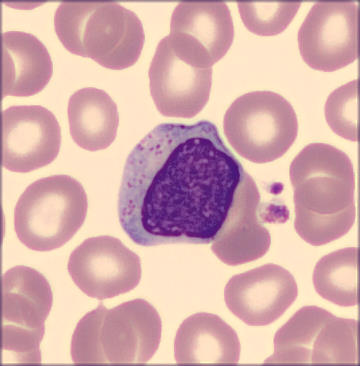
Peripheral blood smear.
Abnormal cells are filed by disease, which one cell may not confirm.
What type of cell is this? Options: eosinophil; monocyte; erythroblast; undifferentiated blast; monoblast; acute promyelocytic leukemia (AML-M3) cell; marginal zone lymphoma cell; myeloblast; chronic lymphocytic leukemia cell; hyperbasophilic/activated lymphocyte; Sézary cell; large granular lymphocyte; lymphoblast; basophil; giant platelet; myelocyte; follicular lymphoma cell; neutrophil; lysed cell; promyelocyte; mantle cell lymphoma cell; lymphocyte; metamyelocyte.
Large granular lymphocyte.